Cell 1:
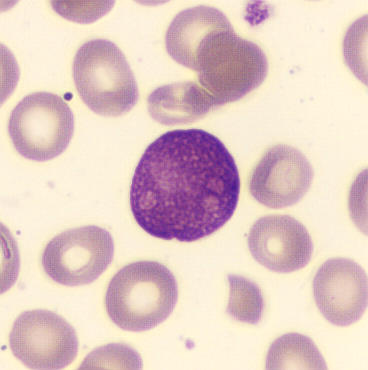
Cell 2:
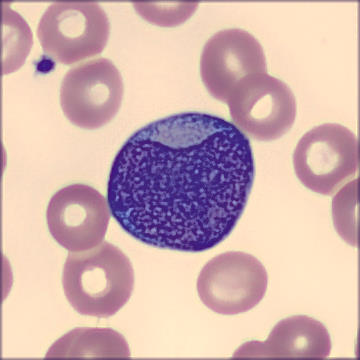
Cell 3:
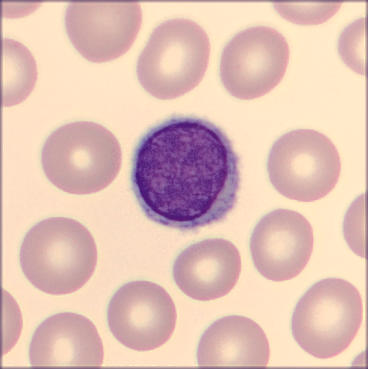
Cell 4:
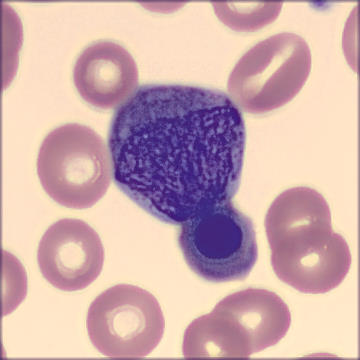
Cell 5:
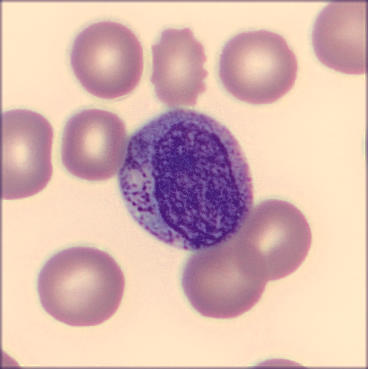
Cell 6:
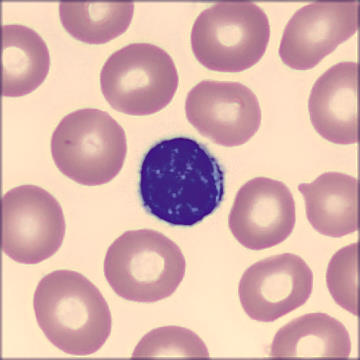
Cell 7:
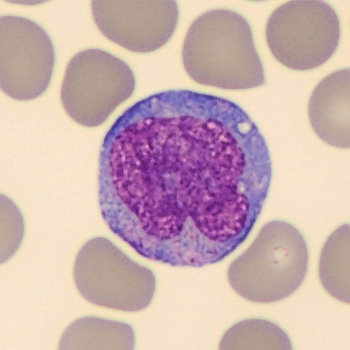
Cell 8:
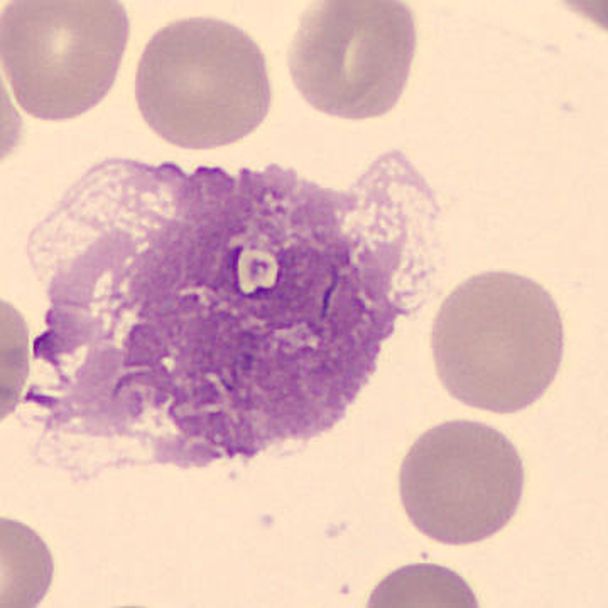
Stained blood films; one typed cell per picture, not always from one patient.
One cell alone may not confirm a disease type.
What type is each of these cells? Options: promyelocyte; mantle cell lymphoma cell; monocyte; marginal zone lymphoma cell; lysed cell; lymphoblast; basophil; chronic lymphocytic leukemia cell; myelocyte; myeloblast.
Cell 1: lymphoblast
Cell 2: myeloblast
Cell 3: marginal zone lymphoma cell
Cell 4: myeloblast
Cell 5: myelocyte
Cell 6: chronic lymphocytic leukemia cell
Cell 7: monocyte
Cell 8: lysed cell